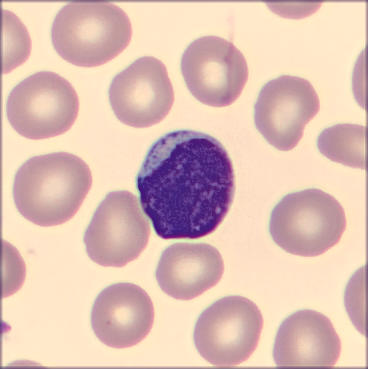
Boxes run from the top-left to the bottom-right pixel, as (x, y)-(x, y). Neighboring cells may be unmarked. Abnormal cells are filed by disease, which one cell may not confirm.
Microscope photo of a blood film.
Chronic lymphocytic leukemia cell: (134, 126)-(235, 240)